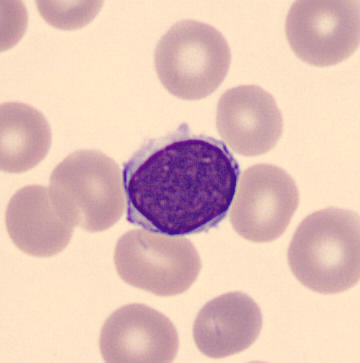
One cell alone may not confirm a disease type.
Stained blood film.
Cell type: marginal zone lymphoma cell.